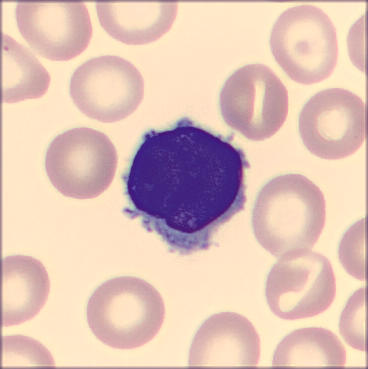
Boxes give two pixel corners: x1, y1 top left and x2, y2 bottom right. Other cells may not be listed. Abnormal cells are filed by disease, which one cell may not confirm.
Microscope photo of a blood film.
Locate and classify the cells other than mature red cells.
Sézary cell: x1=122 y1=115 x2=248 y2=255